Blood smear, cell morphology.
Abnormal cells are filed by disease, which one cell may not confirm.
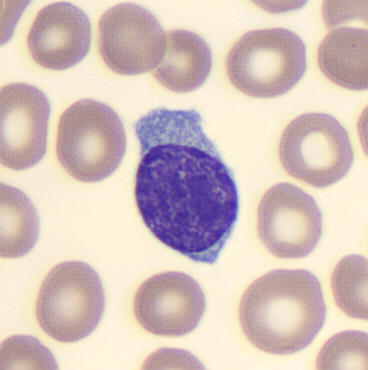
The cell is a chronic lymphocytic leukemia cell.